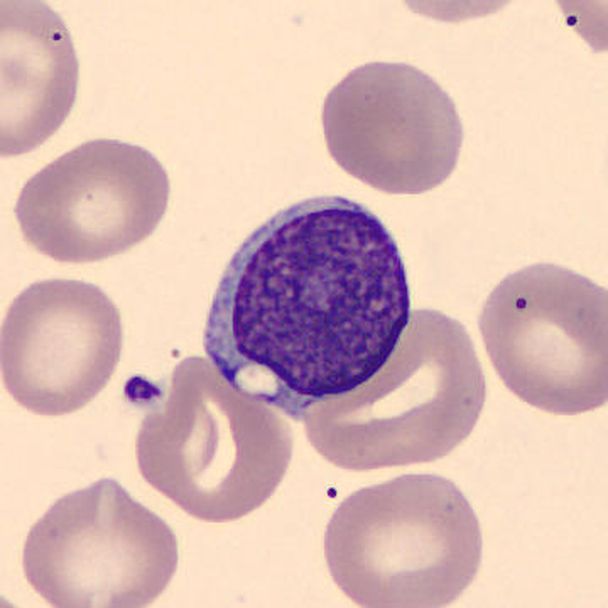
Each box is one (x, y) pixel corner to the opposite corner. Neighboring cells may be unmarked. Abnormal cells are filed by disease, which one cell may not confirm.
Microscope photo of a blood film.
Undifferentiated blast: (204, 195) to (414, 422)